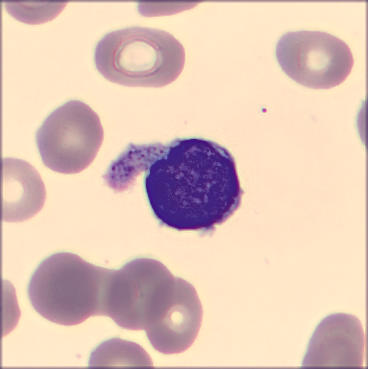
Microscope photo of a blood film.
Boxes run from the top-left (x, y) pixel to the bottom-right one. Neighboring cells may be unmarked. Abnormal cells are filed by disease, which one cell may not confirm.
(142, 135) to (241, 235): acute promyelocytic leukemia (AML-M3) cell